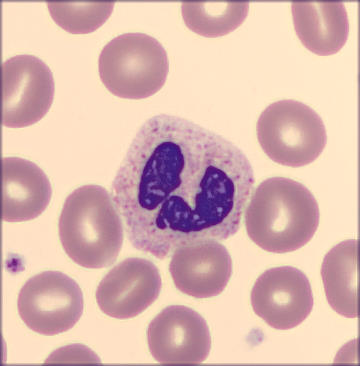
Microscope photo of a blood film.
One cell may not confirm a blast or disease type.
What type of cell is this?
This is a neutrophil.